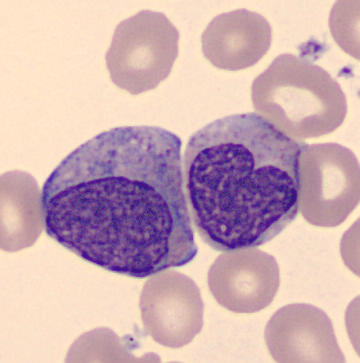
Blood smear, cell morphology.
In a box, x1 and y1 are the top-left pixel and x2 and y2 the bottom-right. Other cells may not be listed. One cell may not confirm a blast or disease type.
Myelocyte: x1=26 y1=125 x2=187 y2=279
Metamyelocyte: x1=182 y1=112 x2=304 y2=253